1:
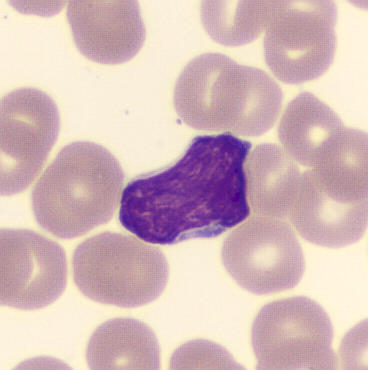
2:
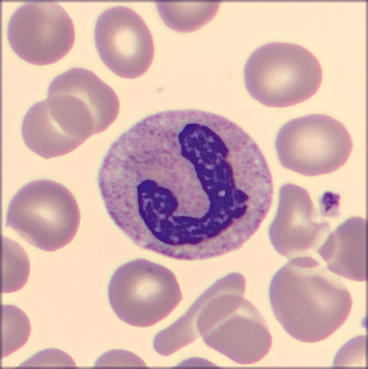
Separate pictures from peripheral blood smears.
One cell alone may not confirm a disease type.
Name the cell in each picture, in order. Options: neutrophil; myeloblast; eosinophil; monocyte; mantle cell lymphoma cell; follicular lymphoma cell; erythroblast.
1: follicular lymphoma cell
2: neutrophil